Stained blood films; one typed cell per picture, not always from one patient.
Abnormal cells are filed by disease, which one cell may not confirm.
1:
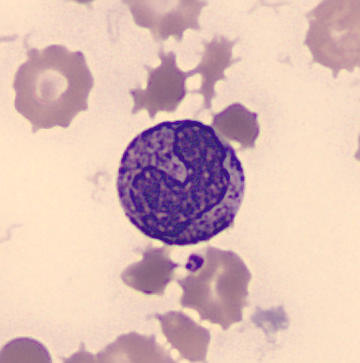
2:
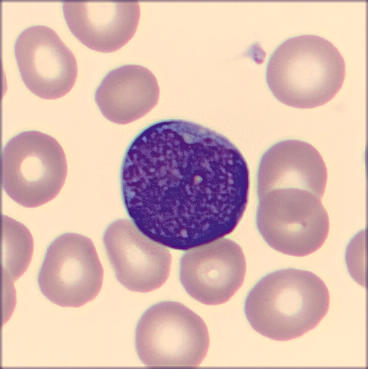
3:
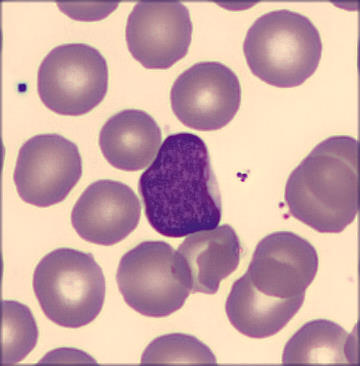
1: metamyelocyte
2: lymphoblast
3: follicular lymphoma cell